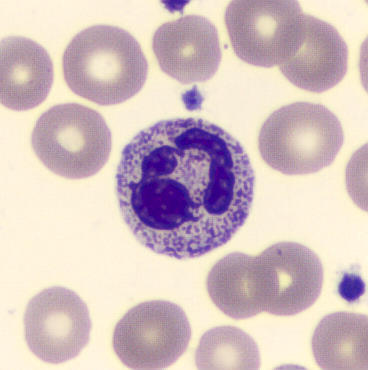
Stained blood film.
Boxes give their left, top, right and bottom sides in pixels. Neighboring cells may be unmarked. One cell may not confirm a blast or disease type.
Neutrophil: left=112, top=116, right=257, bottom=262